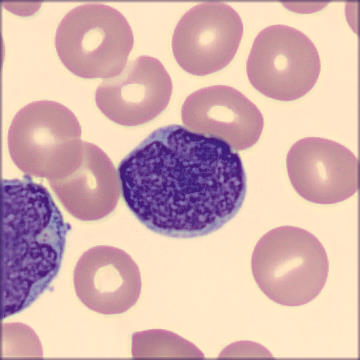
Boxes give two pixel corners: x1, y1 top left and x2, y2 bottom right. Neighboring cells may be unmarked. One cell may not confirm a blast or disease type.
Microscope photo of a blood film.
x1=1 y1=176 x2=68 y2=319: undifferentiated blast
x1=118 y1=121 x2=249 y2=241: undifferentiated blast